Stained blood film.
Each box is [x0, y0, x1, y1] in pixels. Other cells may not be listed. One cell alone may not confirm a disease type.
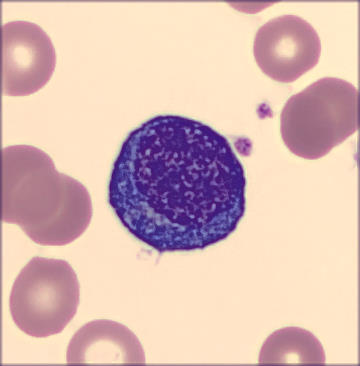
Hyperbasophilic/activated lymphocyte: [103, 112, 247, 257]